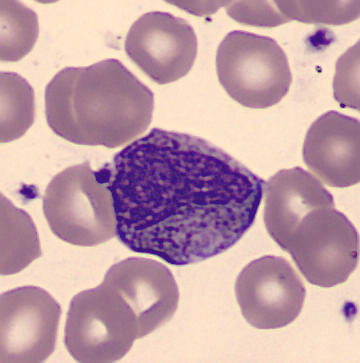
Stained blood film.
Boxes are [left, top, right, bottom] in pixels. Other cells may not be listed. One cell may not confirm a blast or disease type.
Promyelocyte: [100, 124, 264, 266]